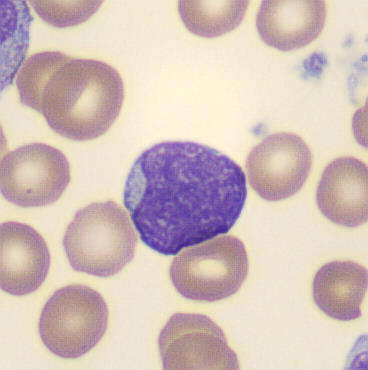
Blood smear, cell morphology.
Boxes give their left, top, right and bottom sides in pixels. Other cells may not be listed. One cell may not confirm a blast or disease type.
Undifferentiated blast: left=121, top=135, right=249, bottom=259